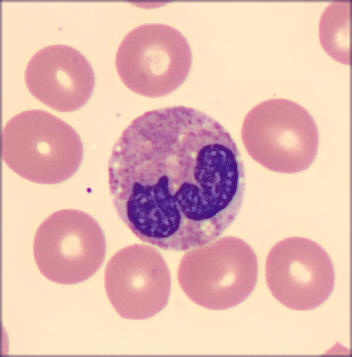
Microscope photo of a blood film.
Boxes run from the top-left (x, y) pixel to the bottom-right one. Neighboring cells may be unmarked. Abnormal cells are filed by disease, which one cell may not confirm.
Eosinophil: (107, 102) to (246, 251)